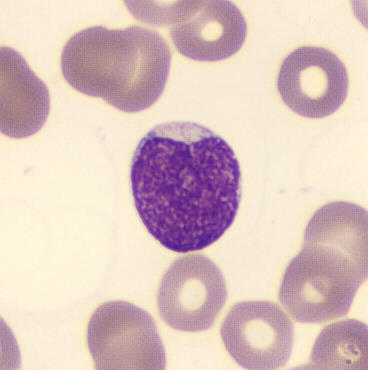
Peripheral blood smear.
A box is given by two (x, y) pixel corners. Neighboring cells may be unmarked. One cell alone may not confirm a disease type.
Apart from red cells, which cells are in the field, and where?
Undifferentiated blast or myeloblast (labeled differently on repeated readings): (127, 119)-(244, 253)